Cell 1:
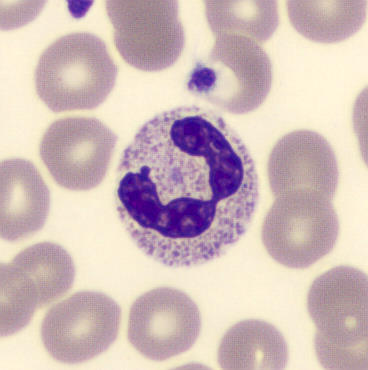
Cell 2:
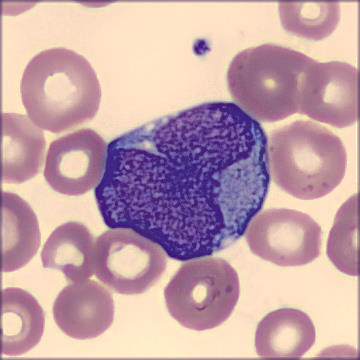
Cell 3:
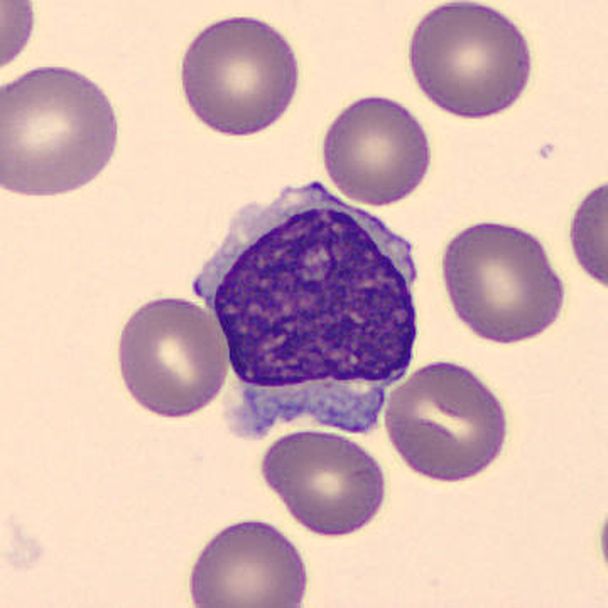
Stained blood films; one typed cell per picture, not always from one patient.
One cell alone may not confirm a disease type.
Cell 1: neutrophil
Cell 2: myeloblast
Cell 3: marginal zone lymphoma cell